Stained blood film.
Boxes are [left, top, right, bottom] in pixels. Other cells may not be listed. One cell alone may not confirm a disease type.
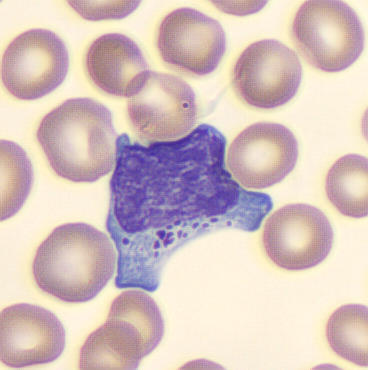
[100, 117, 271, 296]: large granular lymphocyte